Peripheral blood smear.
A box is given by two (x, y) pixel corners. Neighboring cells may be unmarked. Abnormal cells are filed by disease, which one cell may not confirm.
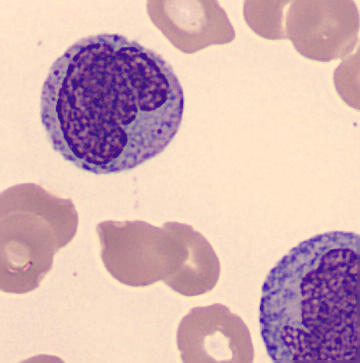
(38, 30)-(185, 176): monoblast